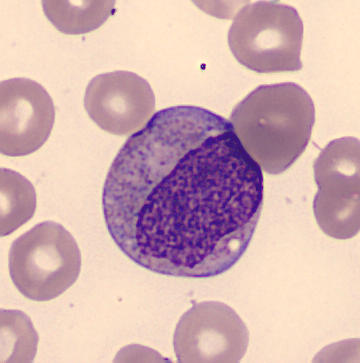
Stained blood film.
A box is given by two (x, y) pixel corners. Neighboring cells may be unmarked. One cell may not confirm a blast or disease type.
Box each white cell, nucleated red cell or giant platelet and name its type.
Myelocyte: (99, 104)-(265, 280)